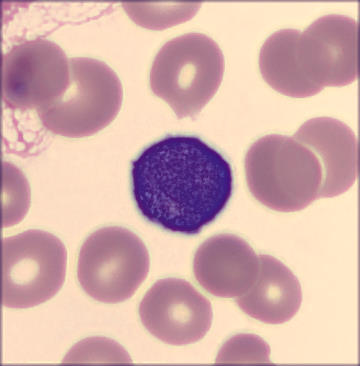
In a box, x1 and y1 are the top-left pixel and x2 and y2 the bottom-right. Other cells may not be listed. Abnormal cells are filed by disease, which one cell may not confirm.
Stained blood film.
Lymphoblast: x1=128 y1=132 x2=235 y2=236